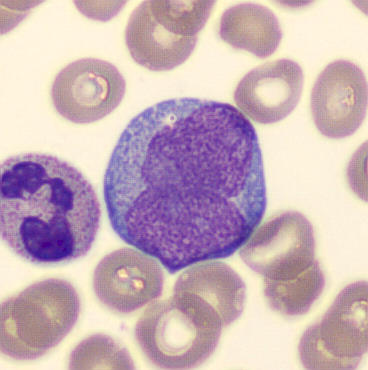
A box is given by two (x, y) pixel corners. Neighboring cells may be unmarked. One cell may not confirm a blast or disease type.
Stained blood film.
(0, 133)-(91, 263): neutrophil
(98, 92)-(275, 275): monoblast